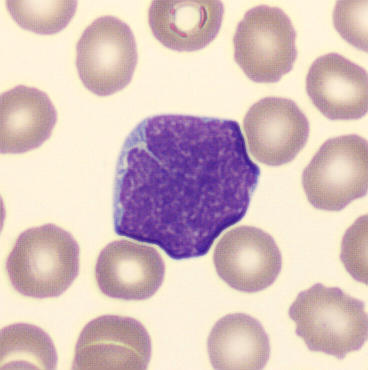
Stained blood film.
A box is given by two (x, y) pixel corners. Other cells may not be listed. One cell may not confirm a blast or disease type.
(110, 107)-(261, 259): mantle cell lymphoma cell